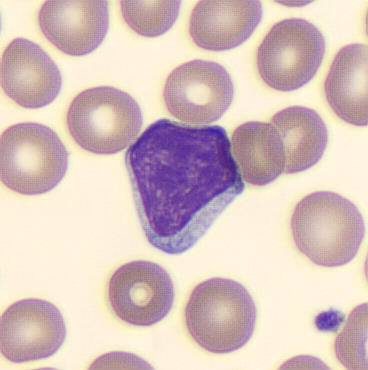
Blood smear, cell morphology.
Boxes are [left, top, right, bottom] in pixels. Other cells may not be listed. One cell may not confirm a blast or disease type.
[123, 116, 246, 256]: chronic lymphocytic leukemia cell